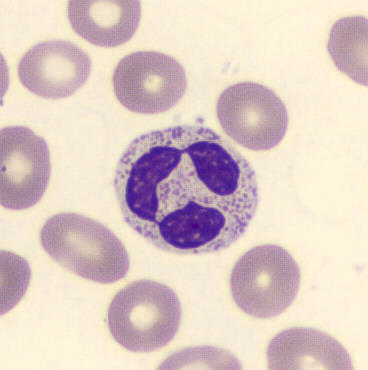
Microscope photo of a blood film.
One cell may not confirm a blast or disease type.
Neutrophil.